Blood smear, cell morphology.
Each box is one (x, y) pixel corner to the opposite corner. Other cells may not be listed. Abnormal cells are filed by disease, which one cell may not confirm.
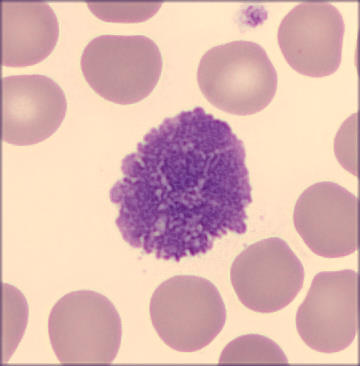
(110, 107) to (252, 262): lysed cell